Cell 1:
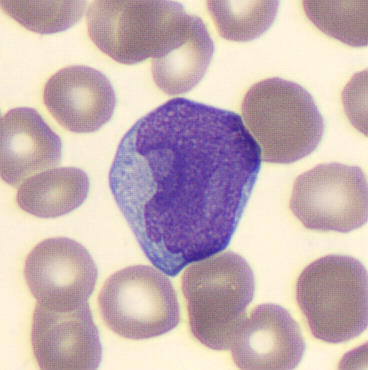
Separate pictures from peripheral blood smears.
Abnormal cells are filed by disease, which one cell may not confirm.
Undifferentiated blast.
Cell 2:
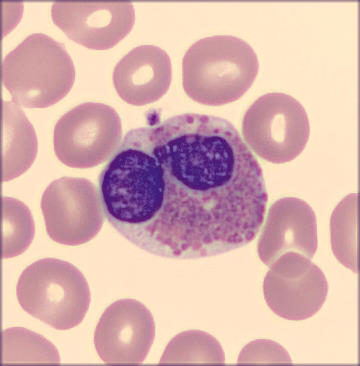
Eosinophil.
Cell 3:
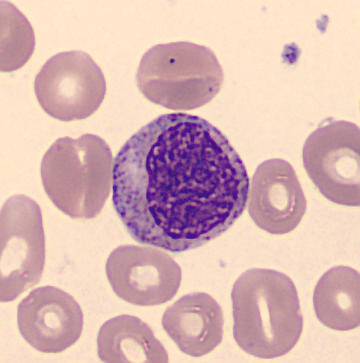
Myelocyte.
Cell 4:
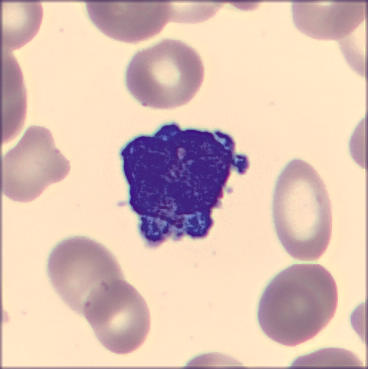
Acute promyelocytic leukemia (AML-M3) cell.